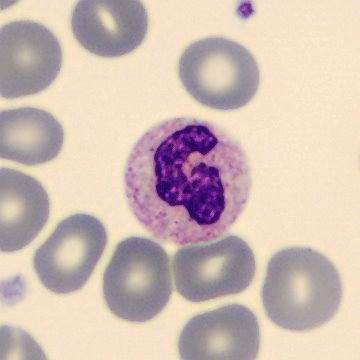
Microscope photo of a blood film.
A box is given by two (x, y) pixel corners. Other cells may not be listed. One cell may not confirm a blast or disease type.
Neutrophil: (122, 114)-(254, 247)